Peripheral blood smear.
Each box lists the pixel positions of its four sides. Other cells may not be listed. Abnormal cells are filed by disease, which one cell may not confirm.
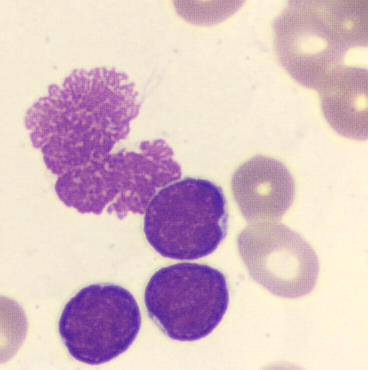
left=54, top=279, right=144, bottom=365: follicular lymphoma cell
left=141, top=174, right=230, bottom=260: follicular lymphoma cell
left=143, top=261, right=230, bottom=342: follicular lymphoma cell
3 cells are marked: follicular lymphoma cell (3).